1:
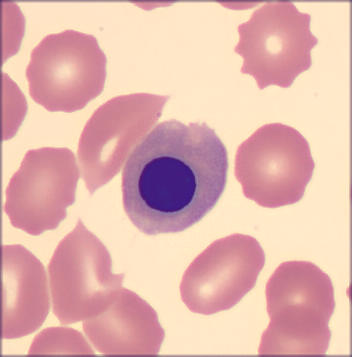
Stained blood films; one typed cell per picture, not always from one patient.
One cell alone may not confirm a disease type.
Erythroblast.
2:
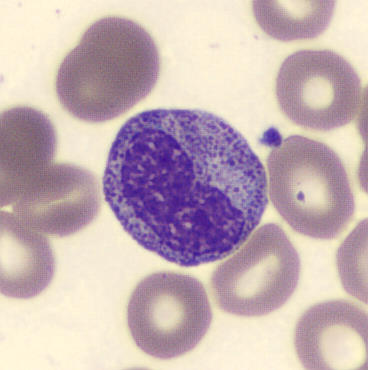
Metamyelocyte.
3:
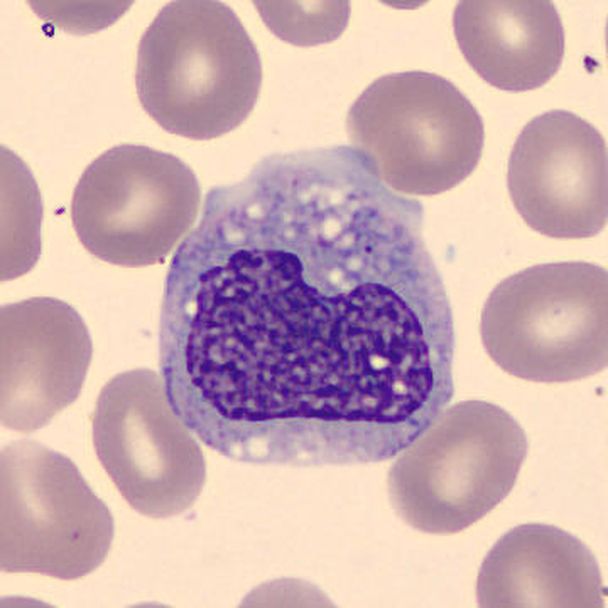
Monocyte.
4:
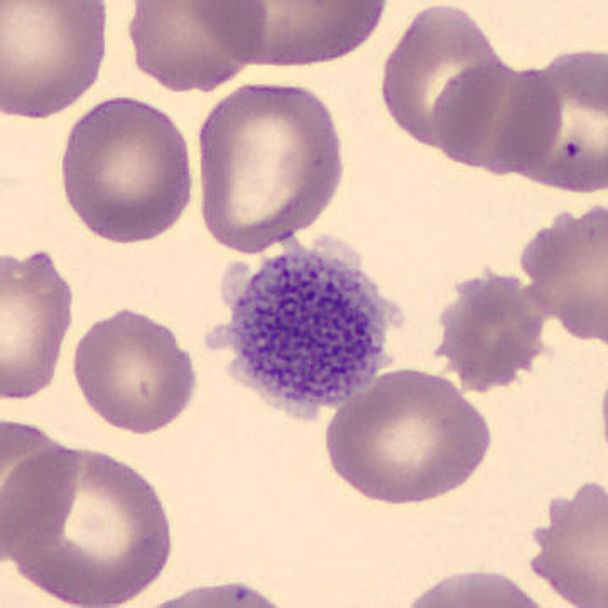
Giant platelet.